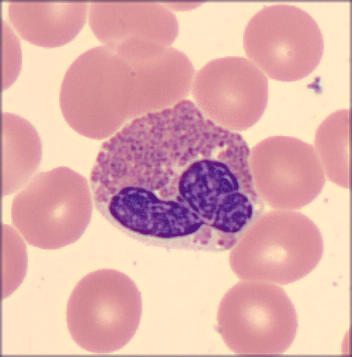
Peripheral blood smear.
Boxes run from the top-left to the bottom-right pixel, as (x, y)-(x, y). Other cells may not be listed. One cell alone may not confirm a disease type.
(91, 99)-(256, 254): eosinophil